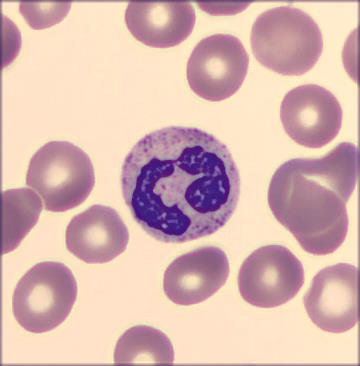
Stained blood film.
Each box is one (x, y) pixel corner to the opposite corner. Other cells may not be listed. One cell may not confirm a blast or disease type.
Neutrophil: (120, 123) to (241, 246)